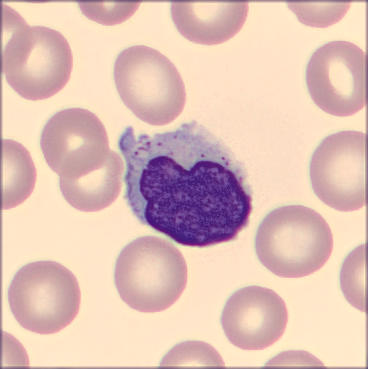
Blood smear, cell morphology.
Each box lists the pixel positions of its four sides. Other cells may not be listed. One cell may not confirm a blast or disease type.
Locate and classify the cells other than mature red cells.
Large granular lymphocyte: left=123, top=121, right=252, bottom=249